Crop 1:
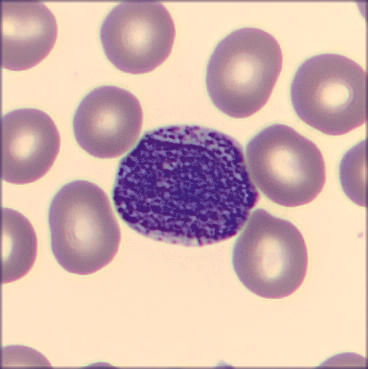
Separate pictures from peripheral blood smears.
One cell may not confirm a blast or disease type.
Myelocyte.
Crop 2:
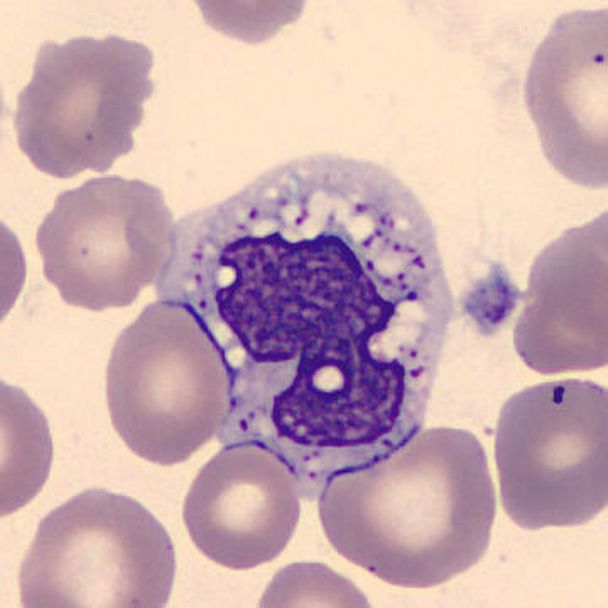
Monocyte.
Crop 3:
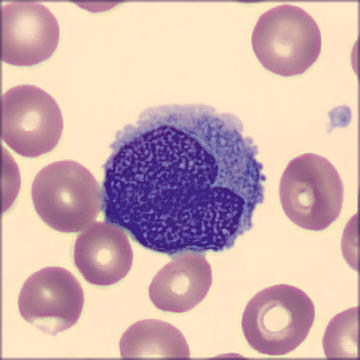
Acute promyelocytic leukemia (AML-M3) cell.
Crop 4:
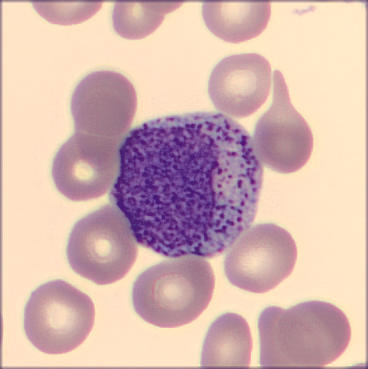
Promyelocyte.